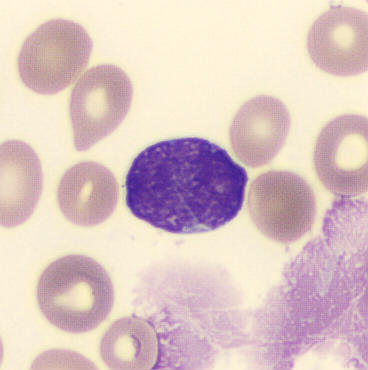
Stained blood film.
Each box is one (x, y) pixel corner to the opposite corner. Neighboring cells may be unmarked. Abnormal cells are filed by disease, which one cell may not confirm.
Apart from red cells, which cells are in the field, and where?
Mantle cell lymphoma cell: (123, 133) to (249, 240)
Lysed cell: (270, 183) to (368, 370)